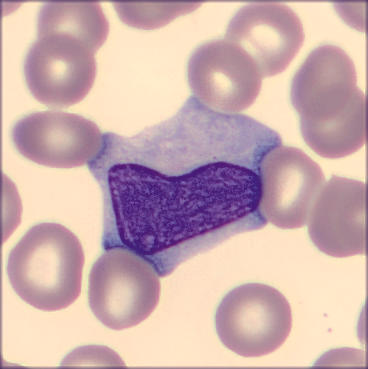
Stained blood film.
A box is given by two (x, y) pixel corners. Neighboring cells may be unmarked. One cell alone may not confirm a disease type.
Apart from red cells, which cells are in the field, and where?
Hyperbasophilic/activated lymphocyte: (90, 98)-(285, 276)